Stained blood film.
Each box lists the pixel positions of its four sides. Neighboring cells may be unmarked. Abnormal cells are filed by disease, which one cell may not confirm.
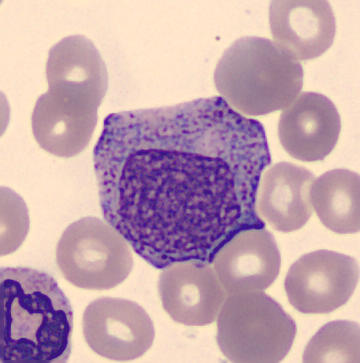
Promyelocyte: left=91, top=96, right=272, bottom=270